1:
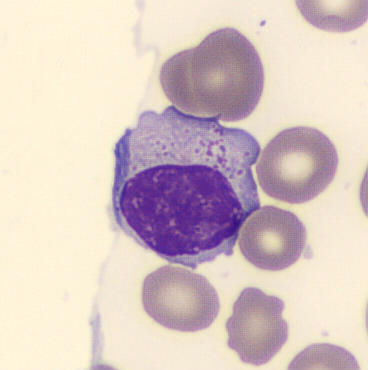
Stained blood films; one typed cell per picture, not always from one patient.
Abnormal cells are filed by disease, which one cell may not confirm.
Large granular lymphocyte.
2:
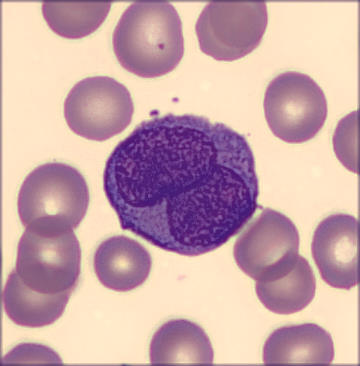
Acute promyelocytic leukemia (AML-M3) cell.
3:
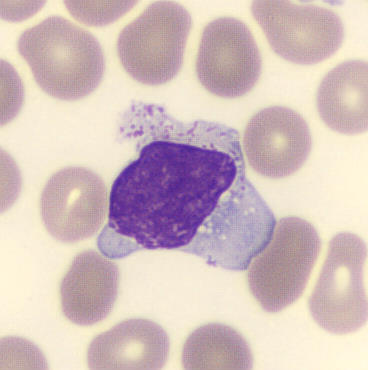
Large granular lymphocyte.
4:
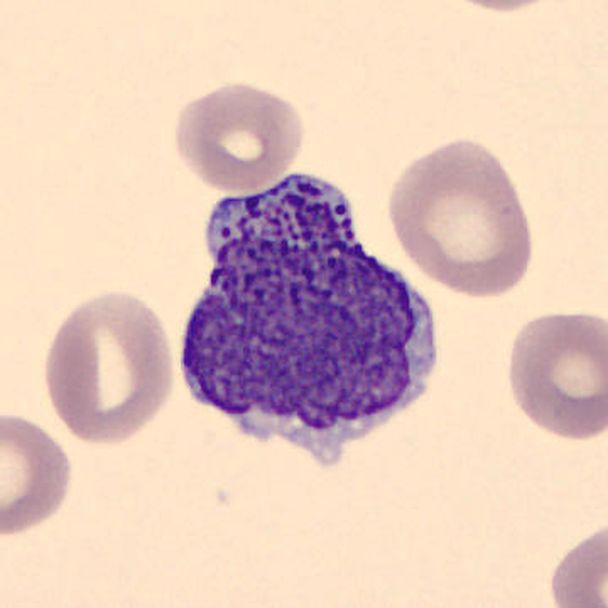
Myeloblast.
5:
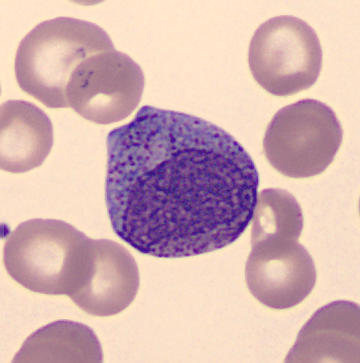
Promyelocyte.
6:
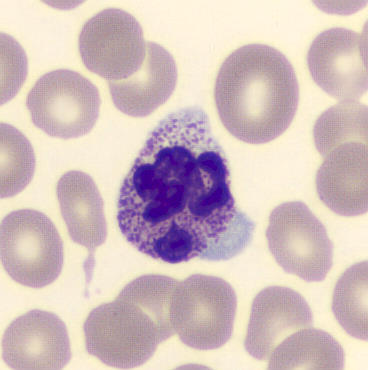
Neutrophil.